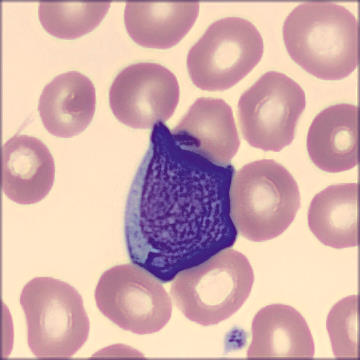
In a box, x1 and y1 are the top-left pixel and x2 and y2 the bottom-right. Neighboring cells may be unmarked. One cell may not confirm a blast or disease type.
Blood smear, cell morphology.
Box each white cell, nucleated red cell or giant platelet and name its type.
Undifferentiated blast: x1=122 y1=122 x2=240 y2=281